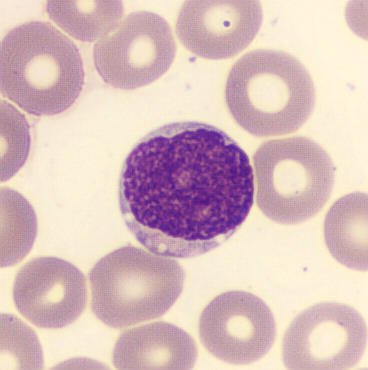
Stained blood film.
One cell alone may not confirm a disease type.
This is a myeloblast.